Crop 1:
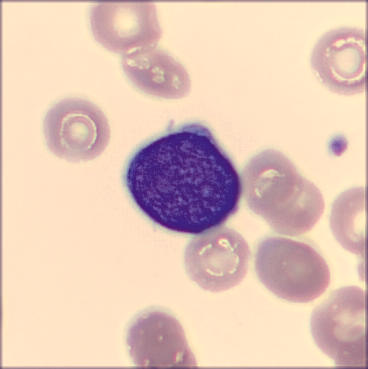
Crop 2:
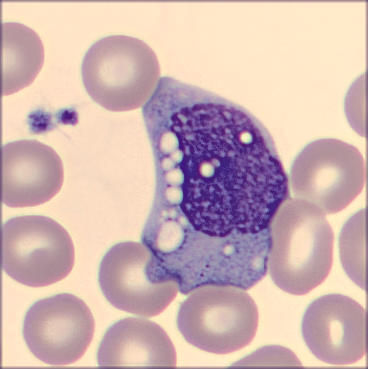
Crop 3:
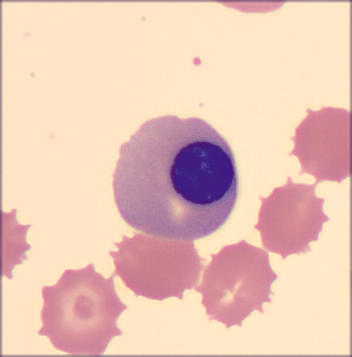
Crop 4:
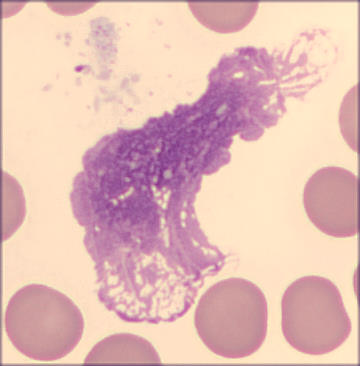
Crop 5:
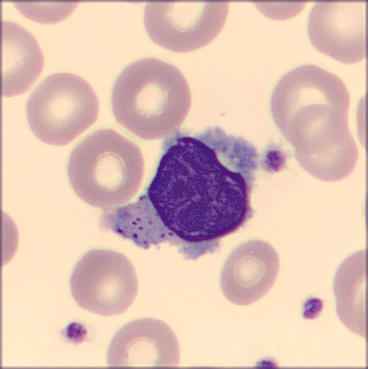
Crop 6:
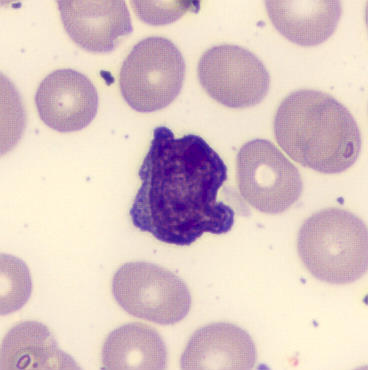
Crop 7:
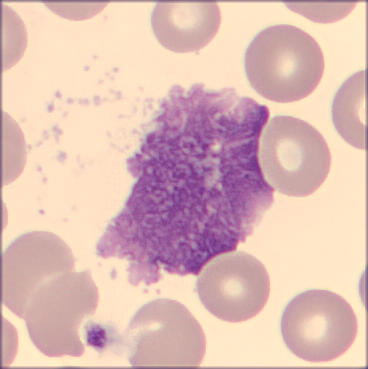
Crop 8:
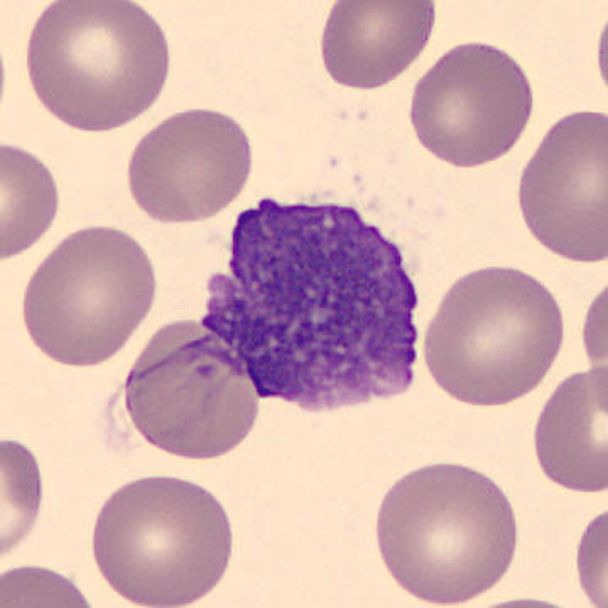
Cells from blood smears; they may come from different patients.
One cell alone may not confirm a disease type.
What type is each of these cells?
Crop 1: lymphoblast
Crop 2: monocyte
Crop 3: erythroblast
Crop 4: lysed cell
Crop 5: large granular lymphocyte
Crop 6: lymphoblast
Crop 7: lysed cell
Crop 8: lysed cell